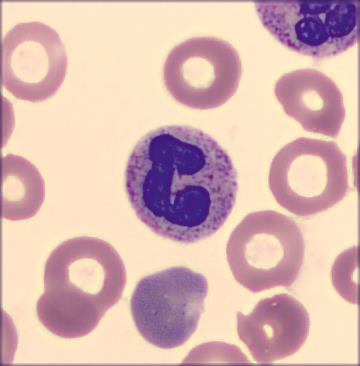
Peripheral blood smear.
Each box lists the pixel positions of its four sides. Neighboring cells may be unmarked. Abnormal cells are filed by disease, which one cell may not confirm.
Neutrophil: left=124, top=122, right=238, bottom=245